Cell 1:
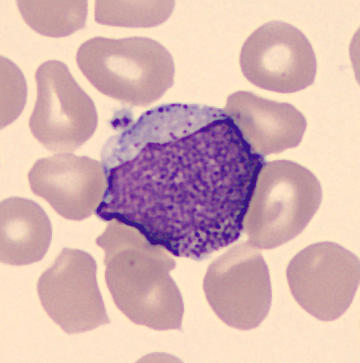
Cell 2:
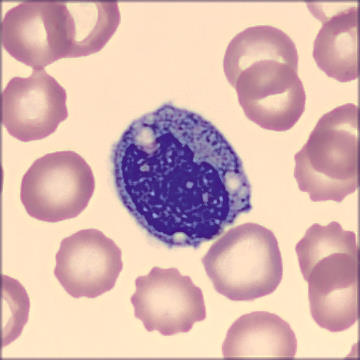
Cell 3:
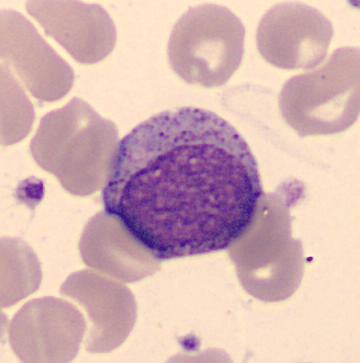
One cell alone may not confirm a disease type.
Stained blood films; one typed cell per picture, not always from one patient.
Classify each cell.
Cell 1: large granular lymphocyte
Cell 2: monocyte
Cell 3: myelocyte